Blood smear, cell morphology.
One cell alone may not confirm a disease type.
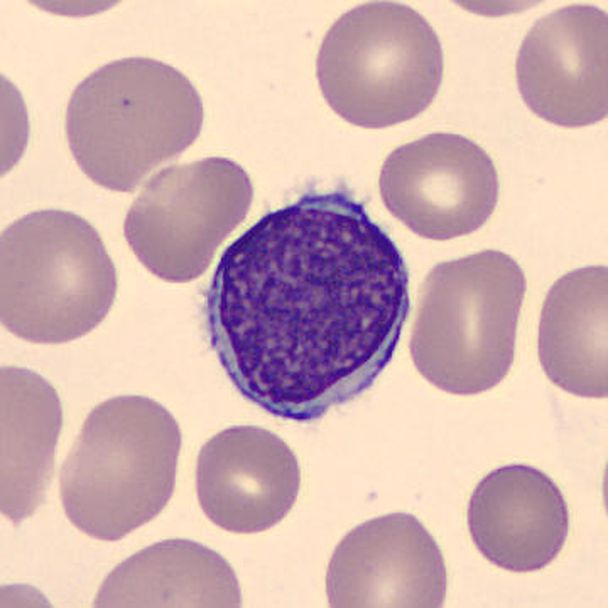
The cell is a marginal zone lymphoma cell.